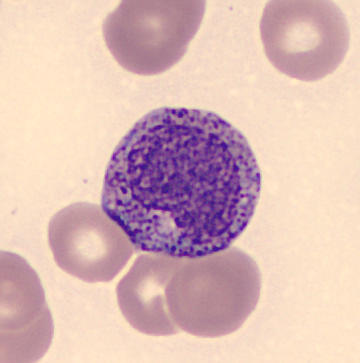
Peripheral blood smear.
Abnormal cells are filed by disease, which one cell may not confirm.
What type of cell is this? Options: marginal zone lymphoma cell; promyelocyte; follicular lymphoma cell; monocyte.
The cell is a promyelocyte.